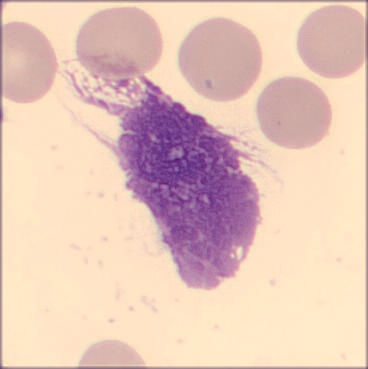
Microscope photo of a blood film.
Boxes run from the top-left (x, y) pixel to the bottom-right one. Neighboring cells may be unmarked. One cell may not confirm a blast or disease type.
(116, 77) to (260, 293): lysed cell